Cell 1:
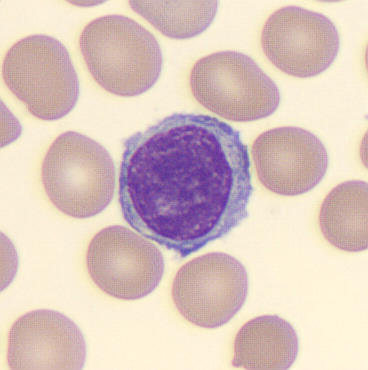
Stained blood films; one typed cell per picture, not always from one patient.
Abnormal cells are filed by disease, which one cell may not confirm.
Mantle cell lymphoma cell.
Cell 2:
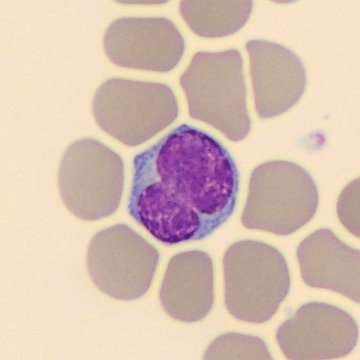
Lymphocyte.
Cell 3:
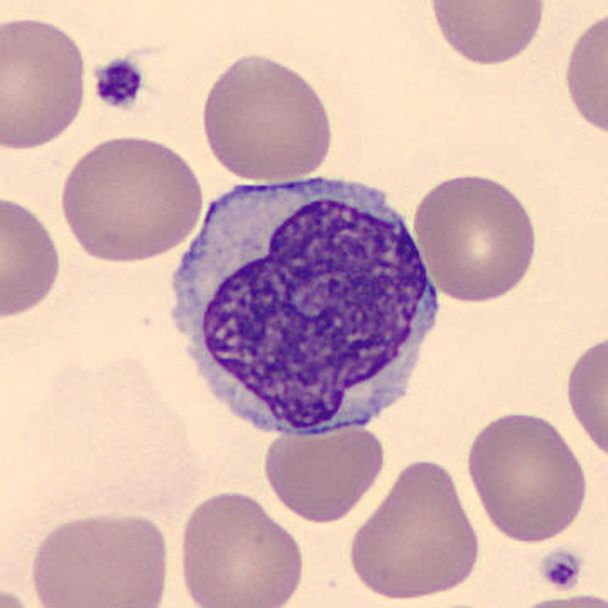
Marginal zone lymphoma cell.